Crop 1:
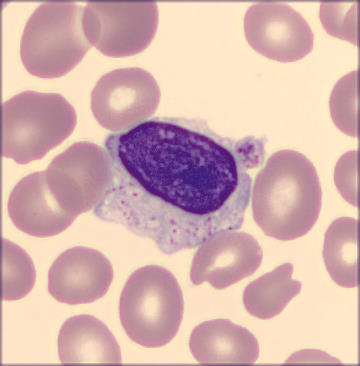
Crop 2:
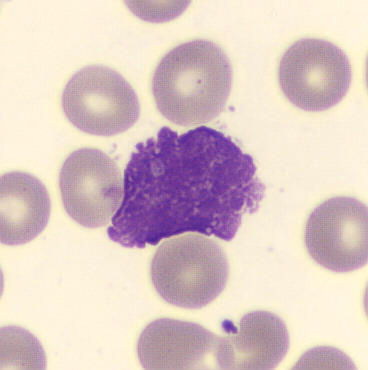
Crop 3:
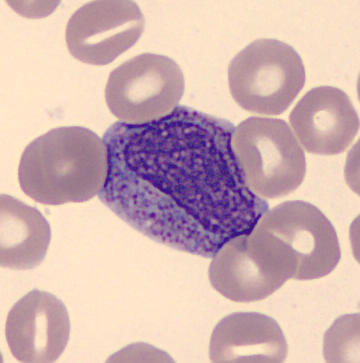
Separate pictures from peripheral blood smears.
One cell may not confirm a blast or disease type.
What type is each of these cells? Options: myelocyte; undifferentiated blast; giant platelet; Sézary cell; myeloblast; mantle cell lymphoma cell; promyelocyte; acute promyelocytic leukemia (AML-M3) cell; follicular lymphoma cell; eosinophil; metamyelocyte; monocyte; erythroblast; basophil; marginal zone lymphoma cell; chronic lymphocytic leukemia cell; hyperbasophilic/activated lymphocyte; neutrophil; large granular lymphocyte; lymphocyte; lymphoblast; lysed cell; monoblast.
Crop 1: large granular lymphocyte
Crop 2: lysed cell
Crop 3: myelocyte